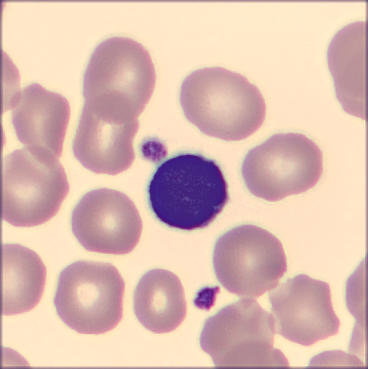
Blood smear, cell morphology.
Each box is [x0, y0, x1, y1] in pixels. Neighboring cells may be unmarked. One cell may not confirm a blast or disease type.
Lymphocyte: [144, 150, 229, 231]